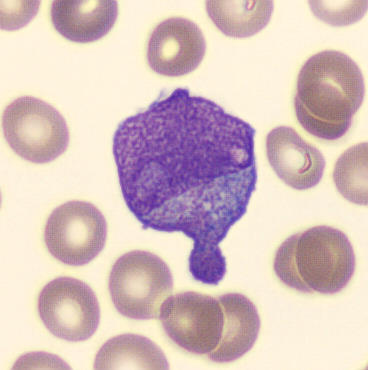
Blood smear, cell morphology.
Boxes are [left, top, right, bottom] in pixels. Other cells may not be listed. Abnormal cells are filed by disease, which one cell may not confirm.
[109, 84, 259, 248]: acute promyelocytic leukemia (AML-M3) cell